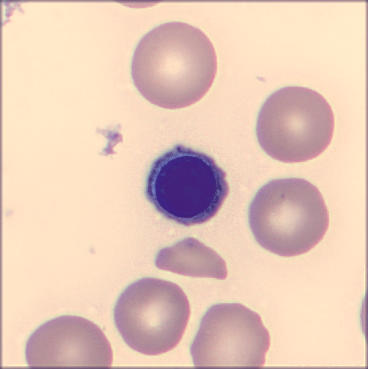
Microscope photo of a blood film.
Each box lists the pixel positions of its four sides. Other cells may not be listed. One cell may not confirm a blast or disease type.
Erythroblast: left=141, top=142, right=229, bottom=226